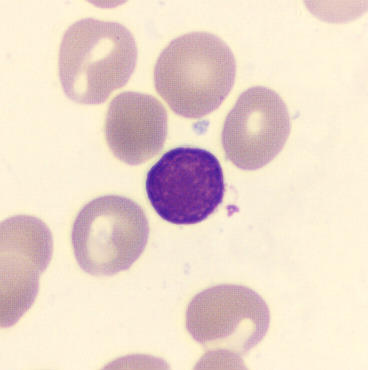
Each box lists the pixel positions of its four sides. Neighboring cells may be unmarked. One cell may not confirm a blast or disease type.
Microscope photo of a blood film.
Follicular lymphoma cell: left=142, top=144, right=228, bottom=225